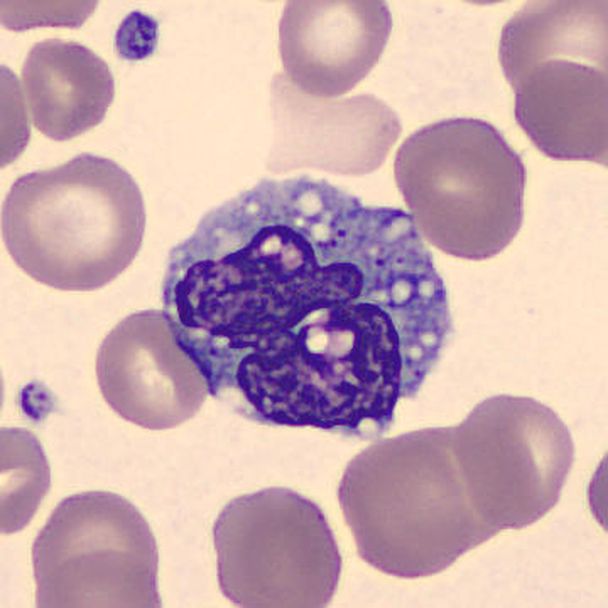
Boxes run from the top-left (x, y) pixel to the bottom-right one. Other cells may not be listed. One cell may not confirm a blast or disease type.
Peripheral blood smear.
Monocyte: (156, 171) to (456, 443)